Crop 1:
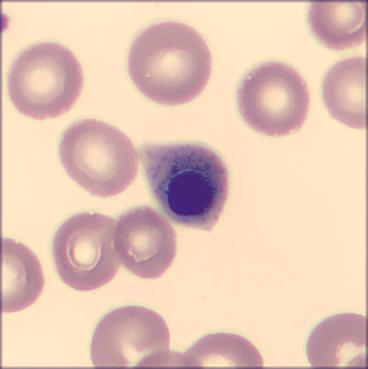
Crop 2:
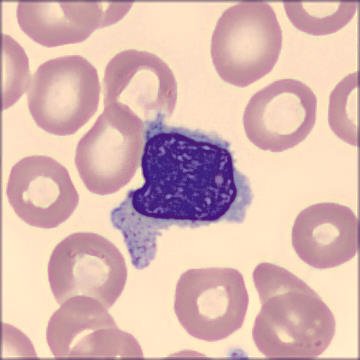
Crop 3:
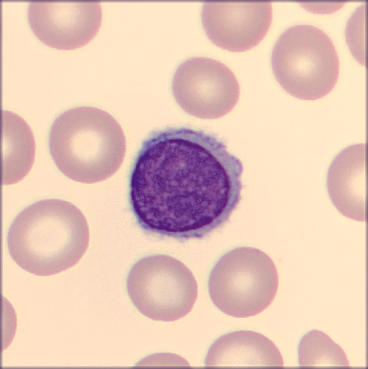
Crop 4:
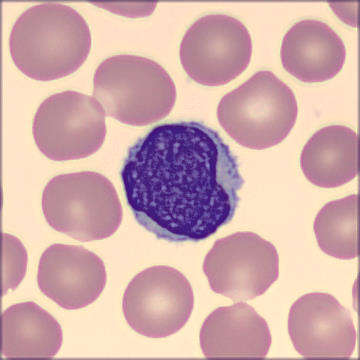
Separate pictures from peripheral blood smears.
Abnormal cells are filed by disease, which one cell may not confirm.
Crop 1: erythroblast
Crop 2: large granular lymphocyte
Crop 3: marginal zone lymphoma cell
Crop 4: chronic lymphocytic leukemia cell